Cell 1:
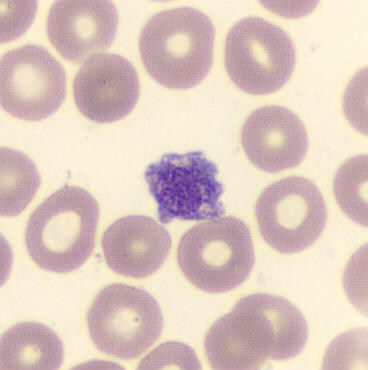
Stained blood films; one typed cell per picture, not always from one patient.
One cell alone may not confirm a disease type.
Giant platelet.
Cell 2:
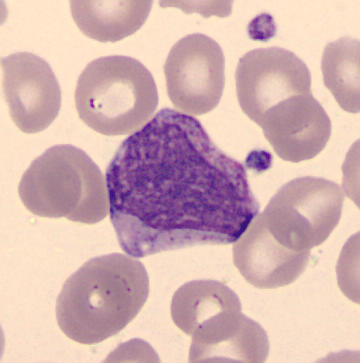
Myelocyte.